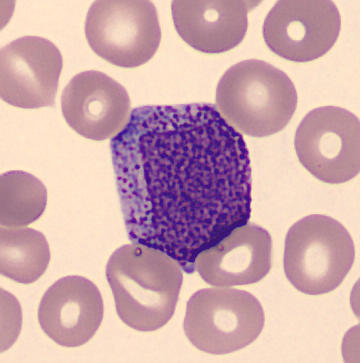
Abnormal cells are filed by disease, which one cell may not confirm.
Blood smear, cell morphology.
Promyelocyte.